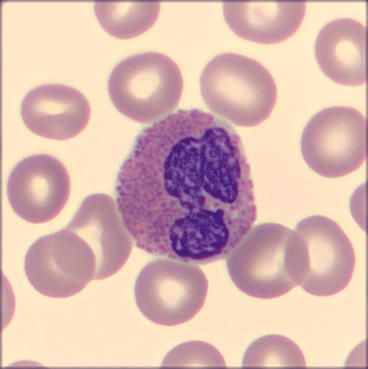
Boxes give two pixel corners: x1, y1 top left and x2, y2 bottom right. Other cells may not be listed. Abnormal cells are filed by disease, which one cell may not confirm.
Microscope photo of a blood film.
x1=114 y1=108 x2=258 y2=263: eosinophil